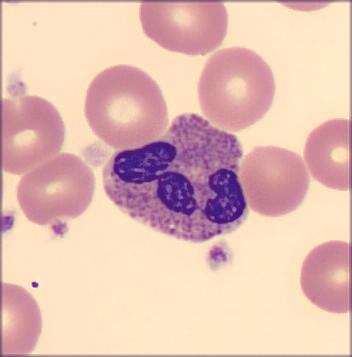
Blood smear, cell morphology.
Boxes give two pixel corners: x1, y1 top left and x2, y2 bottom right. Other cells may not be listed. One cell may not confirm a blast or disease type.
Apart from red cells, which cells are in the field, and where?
Eosinophil: x1=101 y1=111 x2=249 y2=244